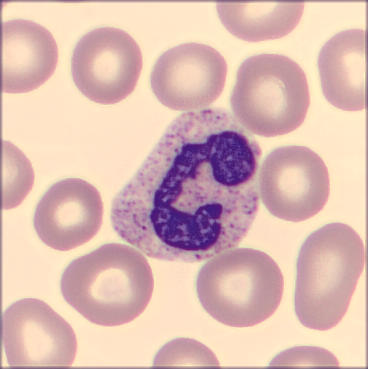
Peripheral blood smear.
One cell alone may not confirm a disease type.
The cell is a neutrophil.